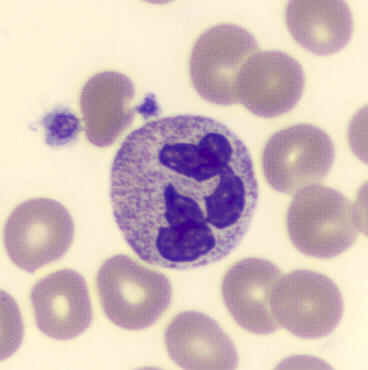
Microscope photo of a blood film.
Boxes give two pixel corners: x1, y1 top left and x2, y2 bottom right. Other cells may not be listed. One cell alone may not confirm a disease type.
x1=105 y1=112 x2=260 y2=272: neutrophil